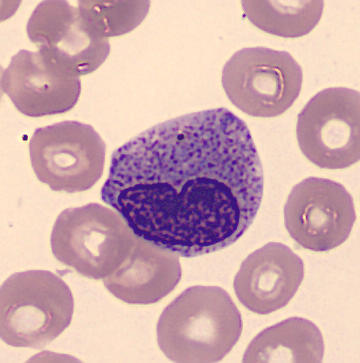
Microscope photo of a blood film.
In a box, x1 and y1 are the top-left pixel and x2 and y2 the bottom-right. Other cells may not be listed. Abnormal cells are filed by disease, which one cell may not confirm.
Metamyelocyte: x1=100 y1=106 x2=267 y2=259